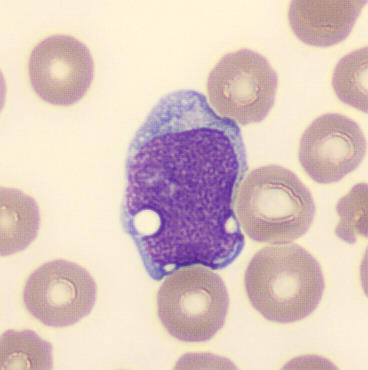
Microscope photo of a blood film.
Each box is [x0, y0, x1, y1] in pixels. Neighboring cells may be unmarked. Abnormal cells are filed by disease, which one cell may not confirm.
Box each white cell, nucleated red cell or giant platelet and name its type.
Myeloblast: [117, 87, 252, 286]